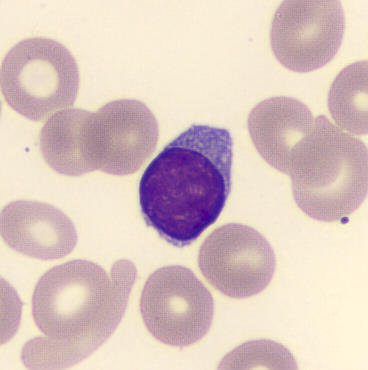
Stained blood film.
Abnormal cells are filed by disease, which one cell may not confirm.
Lymphocyte.